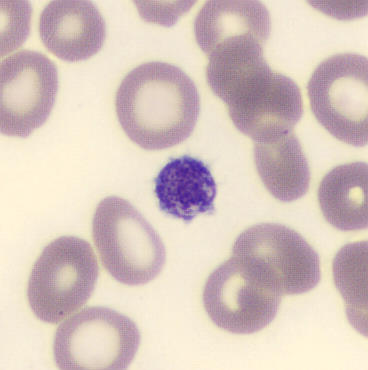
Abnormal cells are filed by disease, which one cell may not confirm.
Stained blood film.
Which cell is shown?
Giant platelet.